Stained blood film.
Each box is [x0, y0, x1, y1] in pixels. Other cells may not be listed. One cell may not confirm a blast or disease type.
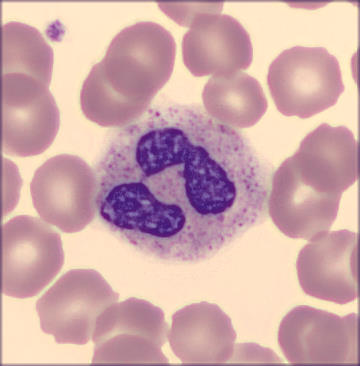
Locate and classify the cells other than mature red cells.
Neutrophil: [92, 101, 268, 265]